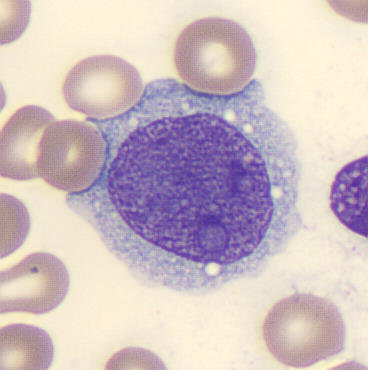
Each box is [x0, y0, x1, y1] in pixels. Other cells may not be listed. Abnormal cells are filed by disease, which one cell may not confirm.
Blood smear, cell morphology.
Monoblast: [71, 71, 303, 296]
Lysed cell: [327, 140, 368, 246]